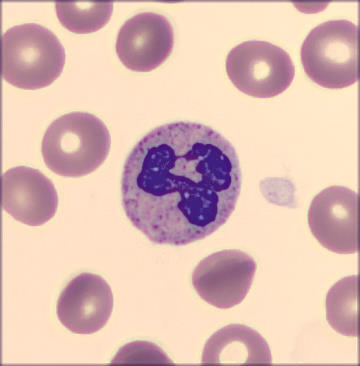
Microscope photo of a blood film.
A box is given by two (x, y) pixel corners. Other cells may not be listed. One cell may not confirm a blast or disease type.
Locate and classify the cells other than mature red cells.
Neutrophil: (119, 119)-(243, 247)